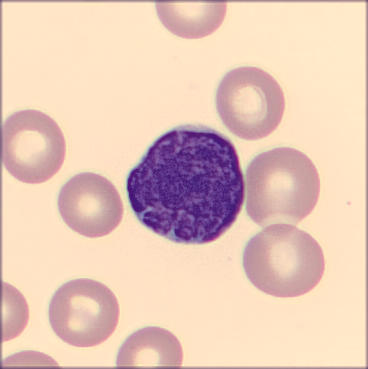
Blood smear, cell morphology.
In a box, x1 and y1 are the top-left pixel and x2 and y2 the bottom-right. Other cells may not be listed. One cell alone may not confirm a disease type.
Lymphoblast: x1=124 y1=123 x2=245 y2=245